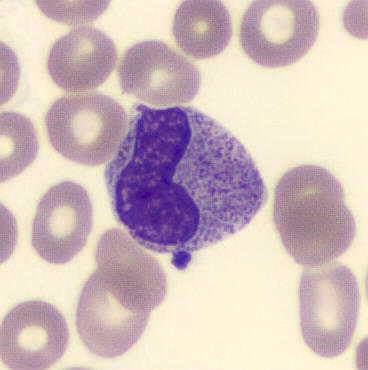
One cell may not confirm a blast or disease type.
Peripheral blood smear.
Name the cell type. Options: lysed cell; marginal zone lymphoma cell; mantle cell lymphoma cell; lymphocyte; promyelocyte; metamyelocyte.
Metamyelocyte.